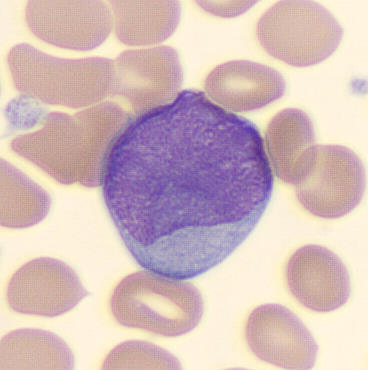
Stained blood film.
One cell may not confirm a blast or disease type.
Classified as a myeloblast.